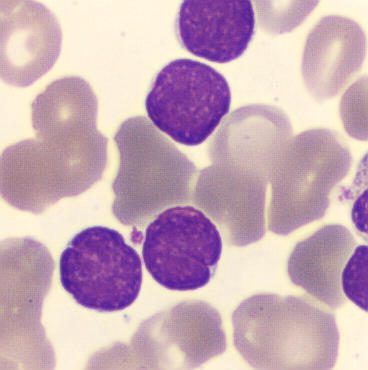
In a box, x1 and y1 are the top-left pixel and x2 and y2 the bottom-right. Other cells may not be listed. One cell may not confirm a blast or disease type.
Peripheral blood smear.
x1=29 y1=212 x2=143 y2=309: follicular lymphoma cell
x1=142 y1=205 x2=222 y2=292: follicular lymphoma cell
x1=144 y1=57 x2=232 y2=144: follicular lymphoma cell
x1=168 y1=0 x2=253 y2=55: follicular lymphoma cell
4 cells are marked: follicular lymphoma cell (4).